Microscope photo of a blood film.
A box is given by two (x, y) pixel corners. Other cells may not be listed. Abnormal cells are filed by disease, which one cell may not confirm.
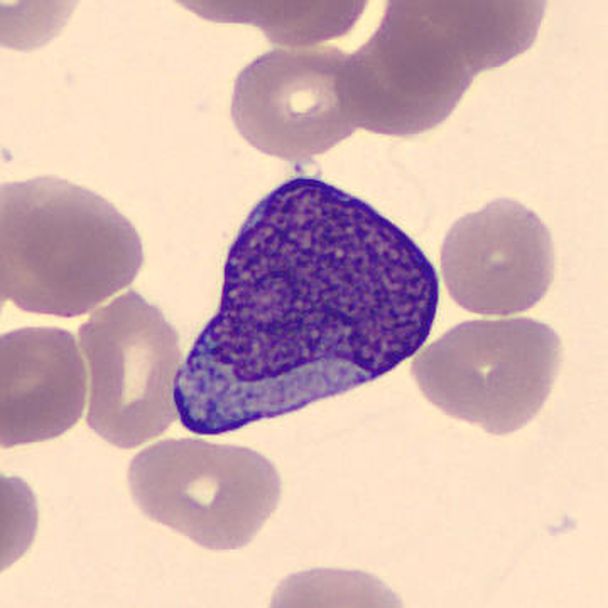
Myeloblast: (173, 174)-(442, 437)